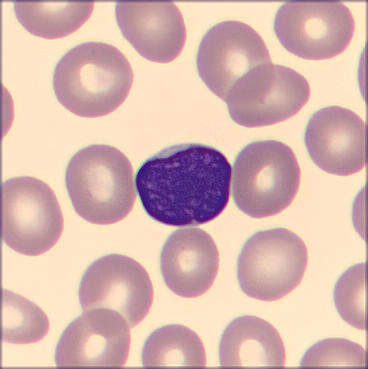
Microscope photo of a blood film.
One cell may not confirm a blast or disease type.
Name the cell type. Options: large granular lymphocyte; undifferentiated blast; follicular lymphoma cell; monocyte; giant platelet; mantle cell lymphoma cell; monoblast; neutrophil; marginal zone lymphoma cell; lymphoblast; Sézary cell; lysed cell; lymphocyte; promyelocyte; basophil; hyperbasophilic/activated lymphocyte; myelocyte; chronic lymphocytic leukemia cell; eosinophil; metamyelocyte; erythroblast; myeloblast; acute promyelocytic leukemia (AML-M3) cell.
Follicular lymphoma cell.